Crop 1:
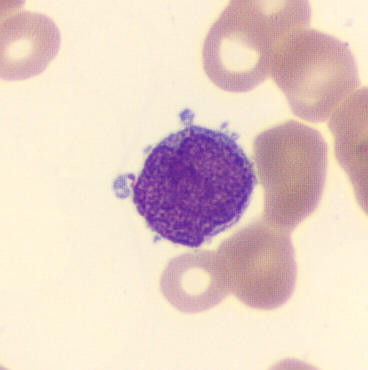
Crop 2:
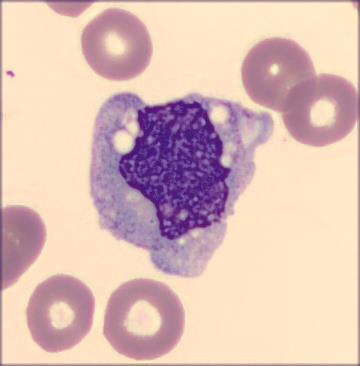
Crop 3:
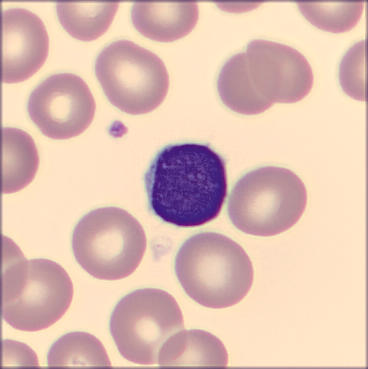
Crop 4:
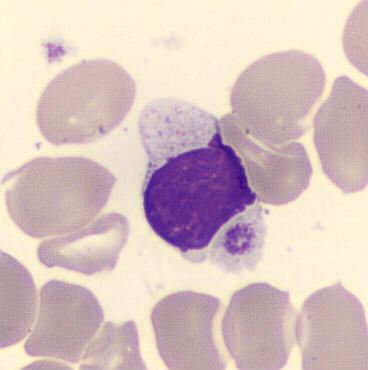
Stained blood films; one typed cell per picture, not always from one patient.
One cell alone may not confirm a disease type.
Crop 1: acute promyelocytic leukemia (AML-M3) cell
Crop 2: monocyte
Crop 3: lymphocyte
Crop 4: lymphocyte